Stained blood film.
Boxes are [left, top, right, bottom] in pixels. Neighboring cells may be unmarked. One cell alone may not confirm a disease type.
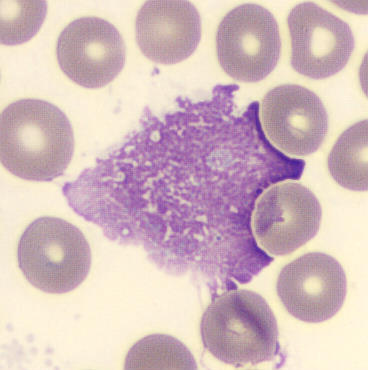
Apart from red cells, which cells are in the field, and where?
Lysed cell: [65, 85, 309, 299]